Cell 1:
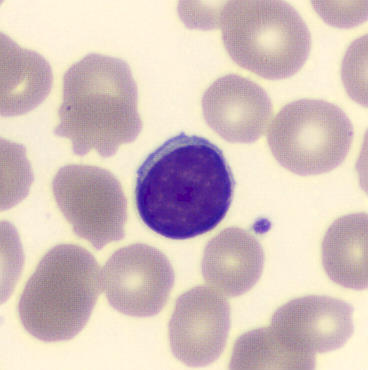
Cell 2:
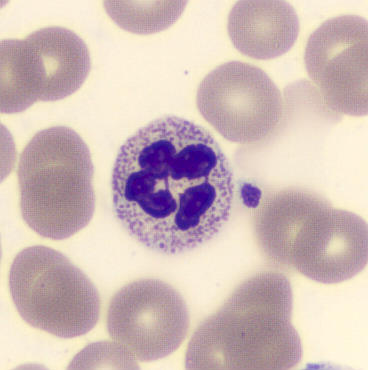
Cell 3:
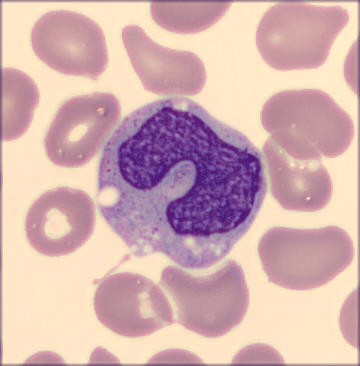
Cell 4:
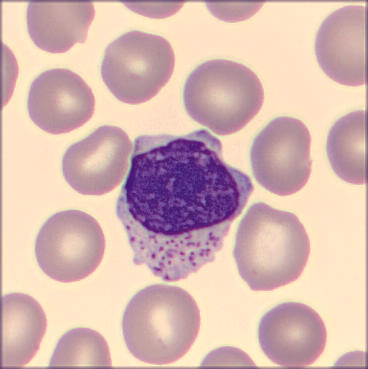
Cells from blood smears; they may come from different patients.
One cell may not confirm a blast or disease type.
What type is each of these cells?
Cell 1: chronic lymphocytic leukemia cell
Cell 2: neutrophil
Cell 3: monocyte
Cell 4: large granular lymphocyte